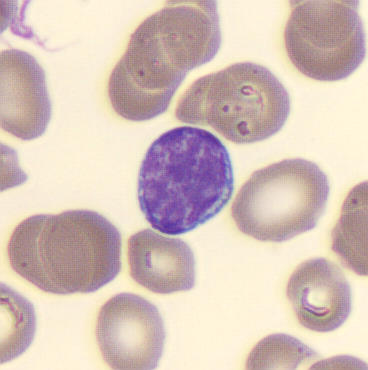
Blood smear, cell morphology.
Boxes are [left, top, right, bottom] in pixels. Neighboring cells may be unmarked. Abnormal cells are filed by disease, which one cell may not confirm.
[132, 122, 238, 239]: chronic lymphocytic leukemia cell